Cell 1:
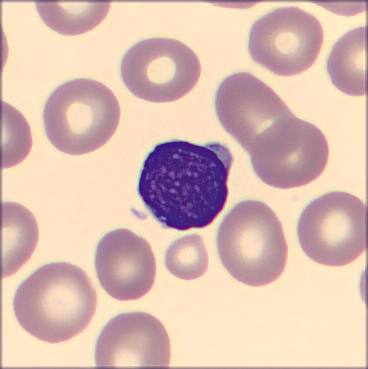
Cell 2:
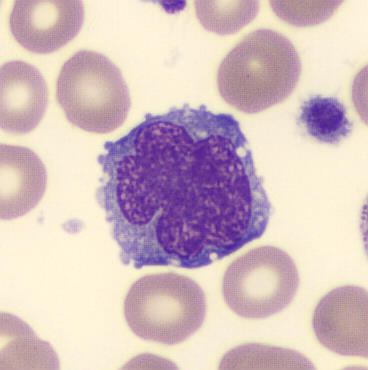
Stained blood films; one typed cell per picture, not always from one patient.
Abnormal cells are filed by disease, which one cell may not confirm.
Cell 1: lymphoblast
Cell 2: monocyte